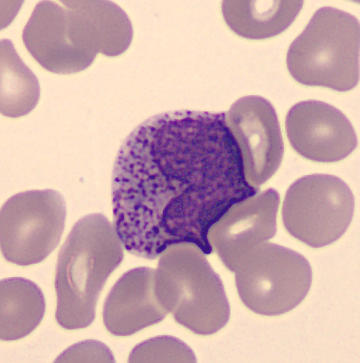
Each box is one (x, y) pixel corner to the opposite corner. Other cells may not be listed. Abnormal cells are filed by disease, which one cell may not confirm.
Microscope photo of a blood film.
(109, 107) to (253, 262): metamyelocyte